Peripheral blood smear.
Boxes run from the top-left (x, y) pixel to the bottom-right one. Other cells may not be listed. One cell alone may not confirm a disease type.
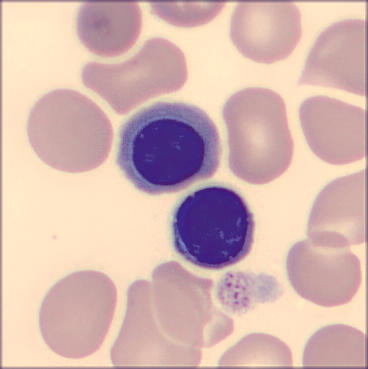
(115, 98) to (221, 195): erythroblast